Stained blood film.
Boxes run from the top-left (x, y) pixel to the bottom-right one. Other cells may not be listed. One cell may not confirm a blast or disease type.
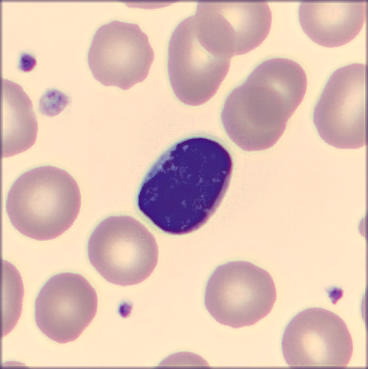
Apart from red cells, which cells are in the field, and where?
Chronic lymphocytic leukemia cell: (135, 133) to (233, 234)